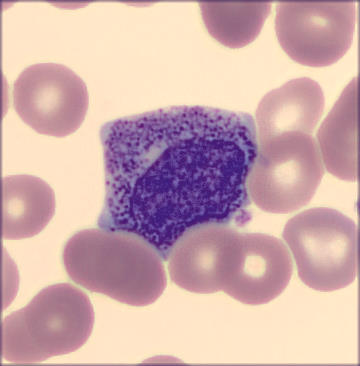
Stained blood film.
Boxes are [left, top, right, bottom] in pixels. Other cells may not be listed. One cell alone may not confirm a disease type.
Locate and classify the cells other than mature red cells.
Myelocyte: [96, 102, 257, 258]